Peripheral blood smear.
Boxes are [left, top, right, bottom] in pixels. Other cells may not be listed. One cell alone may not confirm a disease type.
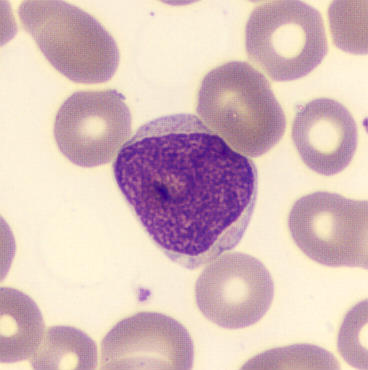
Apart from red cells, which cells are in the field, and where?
Myeloblast: [112, 111, 259, 270]